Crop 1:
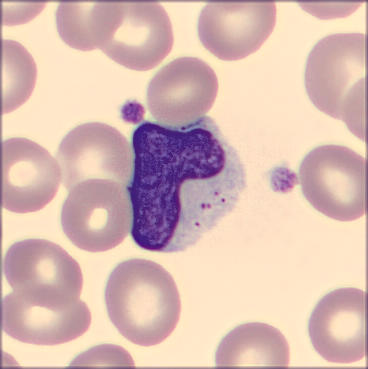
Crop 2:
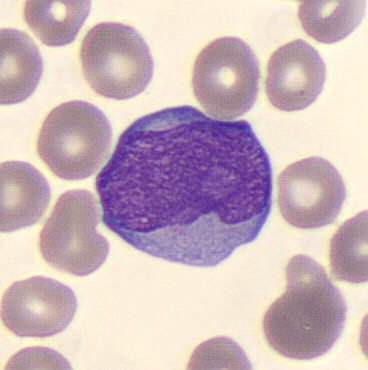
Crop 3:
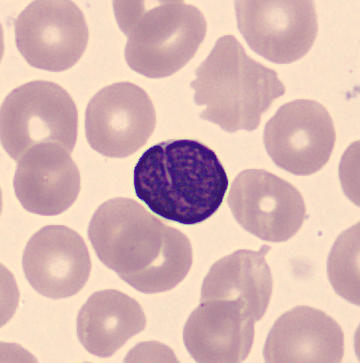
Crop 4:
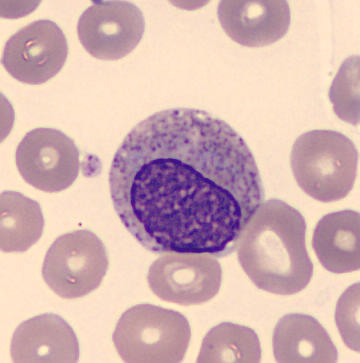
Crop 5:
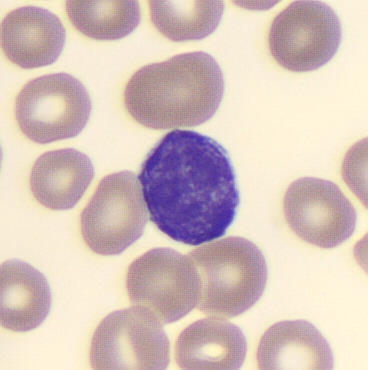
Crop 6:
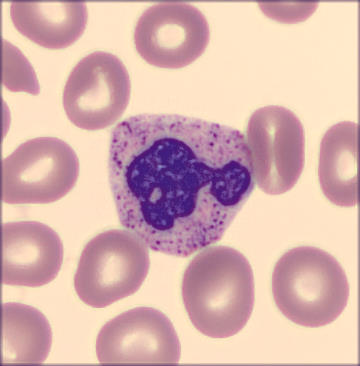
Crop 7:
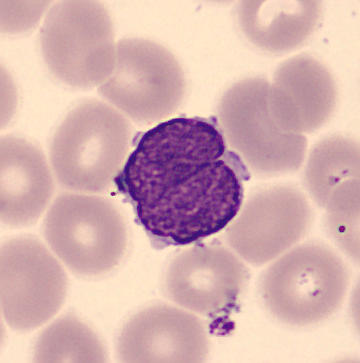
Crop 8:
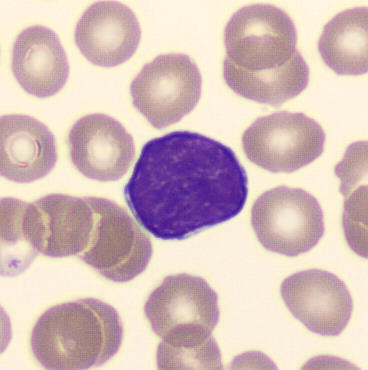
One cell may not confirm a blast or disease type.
Stained blood films; one typed cell per picture, not always from one patient.
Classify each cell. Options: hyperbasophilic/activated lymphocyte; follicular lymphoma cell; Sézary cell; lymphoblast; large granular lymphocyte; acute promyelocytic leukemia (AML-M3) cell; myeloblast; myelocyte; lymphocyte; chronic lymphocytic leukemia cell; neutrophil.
Crop 1: large granular lymphocyte
Crop 2: myeloblast
Crop 3: follicular lymphoma cell
Crop 4: myelocyte
Crop 5: chronic lymphocytic leukemia cell
Crop 6: neutrophil
Crop 7: Sézary cell
Crop 8: lymphocyte